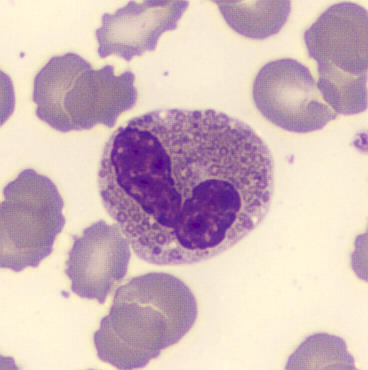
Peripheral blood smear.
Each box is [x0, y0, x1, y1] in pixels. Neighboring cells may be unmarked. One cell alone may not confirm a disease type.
[95, 102, 277, 270]: eosinophil